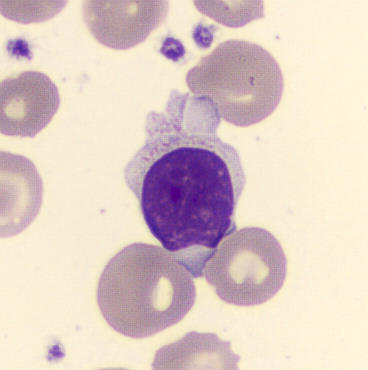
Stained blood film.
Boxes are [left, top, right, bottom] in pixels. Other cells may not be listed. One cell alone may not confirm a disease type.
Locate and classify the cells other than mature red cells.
Large granular lymphocyte: [124, 95, 246, 276]